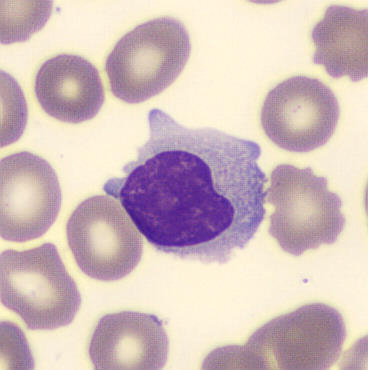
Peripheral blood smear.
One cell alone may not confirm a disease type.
Cell type: hyperbasophilic/activated lymphocyte.